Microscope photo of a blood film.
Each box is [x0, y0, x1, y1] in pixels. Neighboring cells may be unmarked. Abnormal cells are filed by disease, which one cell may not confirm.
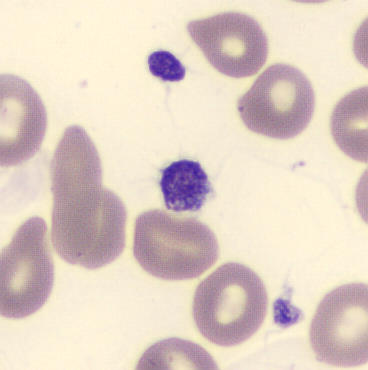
[150, 147, 201, 210]: giant platelet